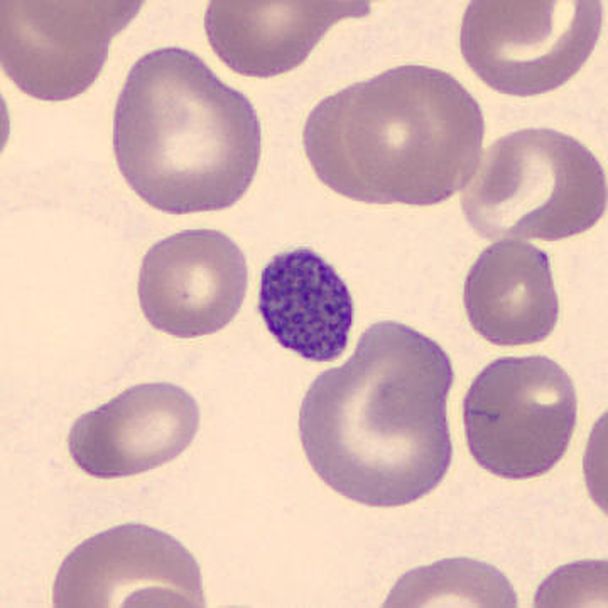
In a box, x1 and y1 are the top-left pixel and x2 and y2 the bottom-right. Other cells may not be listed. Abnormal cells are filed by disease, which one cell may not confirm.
Microscope photo of a blood film.
Giant platelet: x1=238 y1=232 x2=370 y2=368